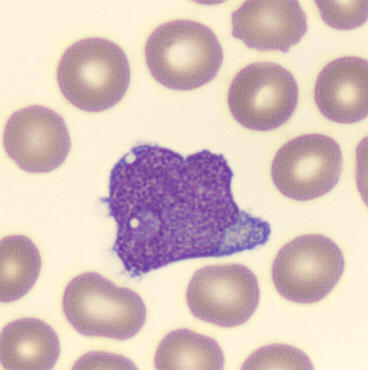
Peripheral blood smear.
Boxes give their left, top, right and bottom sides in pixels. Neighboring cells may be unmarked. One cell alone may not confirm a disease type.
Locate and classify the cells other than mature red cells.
Undifferentiated blast: left=100, top=136, right=267, bottom=280